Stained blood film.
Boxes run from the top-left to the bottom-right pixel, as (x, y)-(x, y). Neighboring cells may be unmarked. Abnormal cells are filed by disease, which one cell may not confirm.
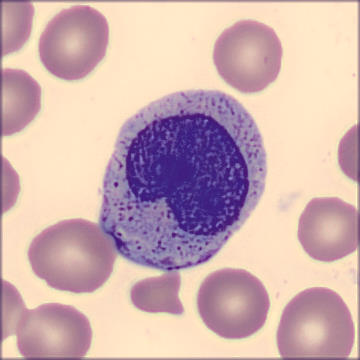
Acute promyelocytic leukemia (AML-M3) cell: (96, 86)-(270, 273)